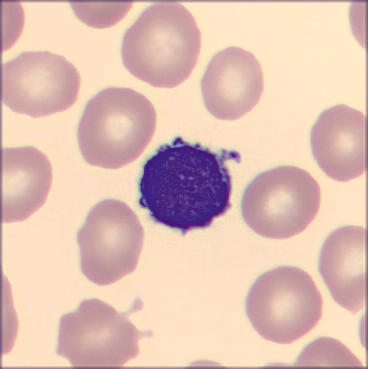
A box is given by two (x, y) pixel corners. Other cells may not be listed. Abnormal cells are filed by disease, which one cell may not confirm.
Blood smear, cell morphology.
Lymphocyte: (137, 135)-(232, 233)